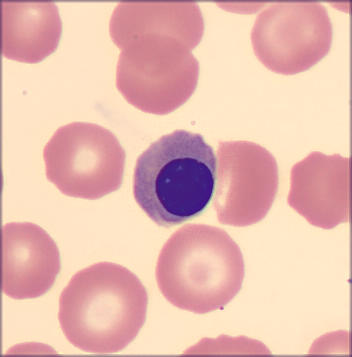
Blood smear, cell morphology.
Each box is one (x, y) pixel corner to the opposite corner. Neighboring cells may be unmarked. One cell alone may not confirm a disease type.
Erythroblast: (131, 130) to (215, 226)